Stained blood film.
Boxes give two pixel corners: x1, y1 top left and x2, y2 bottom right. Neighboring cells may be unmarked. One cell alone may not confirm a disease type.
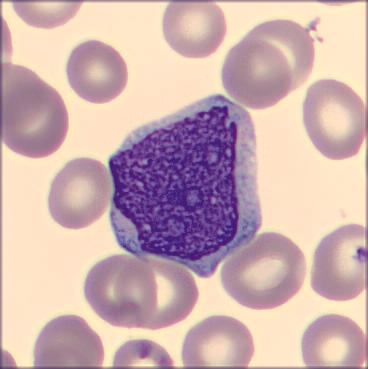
Myeloblast: x1=105 y1=94 x2=262 y2=278